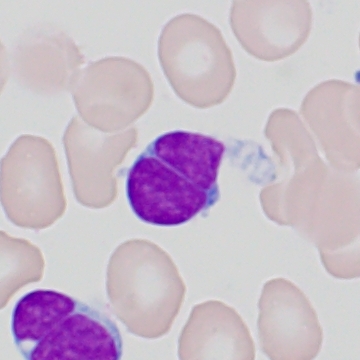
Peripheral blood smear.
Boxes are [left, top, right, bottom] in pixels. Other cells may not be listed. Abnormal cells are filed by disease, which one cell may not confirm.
[3, 268, 131, 360]: lysed cell
[122, 126, 226, 230]: follicular lymphoma cell